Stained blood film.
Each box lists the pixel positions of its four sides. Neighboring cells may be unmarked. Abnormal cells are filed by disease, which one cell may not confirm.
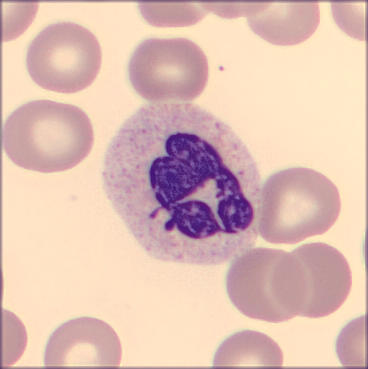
Neutrophil: left=101, top=100, right=260, bottom=269